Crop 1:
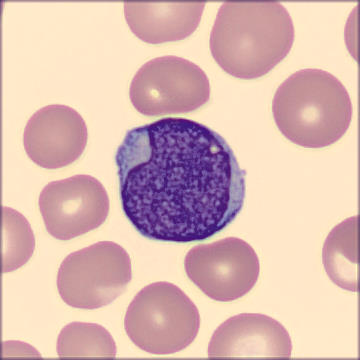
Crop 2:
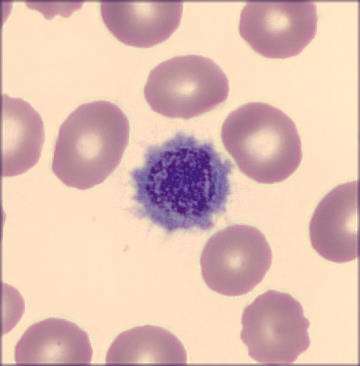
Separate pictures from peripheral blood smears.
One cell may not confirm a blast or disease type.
Crop 1: undifferentiated blast
Crop 2: giant platelet